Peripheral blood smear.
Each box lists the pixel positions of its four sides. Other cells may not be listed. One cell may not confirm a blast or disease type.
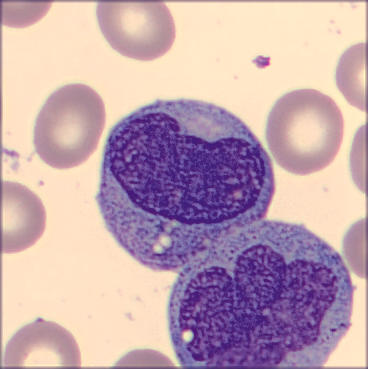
left=97, top=97, right=271, bottom=274: monoblast
left=168, top=225, right=342, bottom=369: monoblast